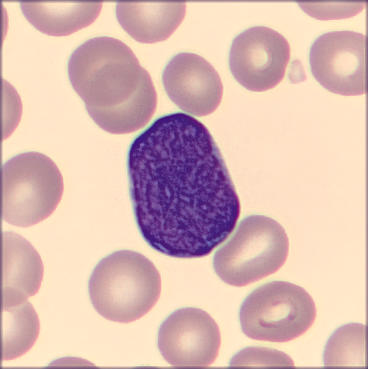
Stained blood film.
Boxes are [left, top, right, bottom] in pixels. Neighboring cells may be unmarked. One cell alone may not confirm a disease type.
[125, 112, 241, 259]: lymphoblast